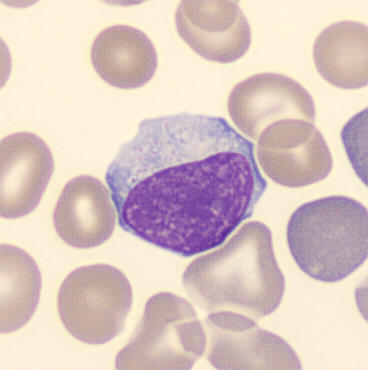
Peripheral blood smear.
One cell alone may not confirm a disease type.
Classified as a hyperbasophilic/activated lymphocyte.